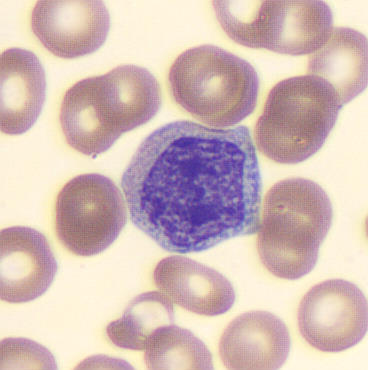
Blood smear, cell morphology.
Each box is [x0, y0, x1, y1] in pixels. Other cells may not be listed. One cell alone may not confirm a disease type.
Myelocyte: [120, 115, 265, 257]